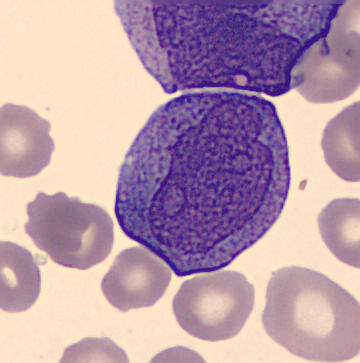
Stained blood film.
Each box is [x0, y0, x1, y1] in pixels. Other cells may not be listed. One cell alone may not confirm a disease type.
Acute promyelocytic leukemia (AML-M3) cell: [113, 89, 290, 276]